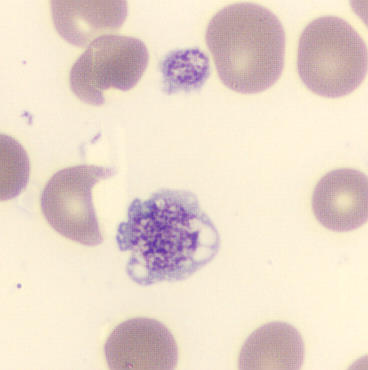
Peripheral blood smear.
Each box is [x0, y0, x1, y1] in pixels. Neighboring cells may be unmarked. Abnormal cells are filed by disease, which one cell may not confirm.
Giant platelet: [114, 185, 222, 287]